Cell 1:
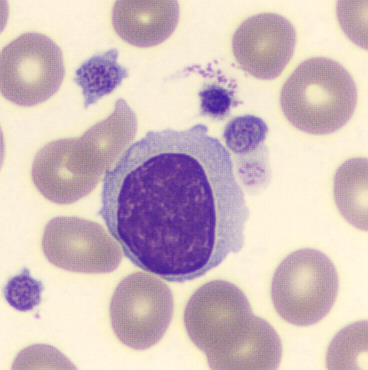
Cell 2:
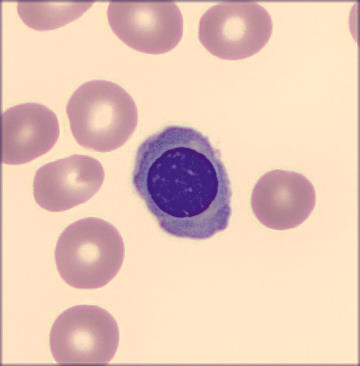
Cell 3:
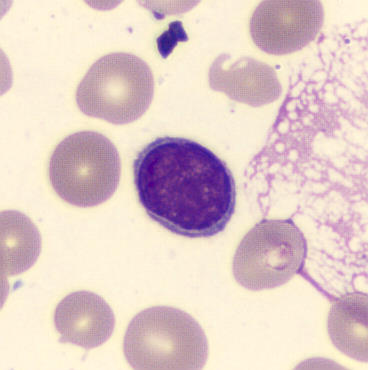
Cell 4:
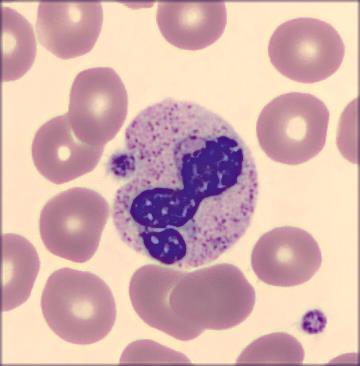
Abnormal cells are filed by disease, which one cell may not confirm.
Separate pictures from peripheral blood smears.
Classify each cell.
Cell 1: hyperbasophilic/activated lymphocyte
Cell 2: erythroblast
Cell 3: lymphocyte
Cell 4: neutrophil